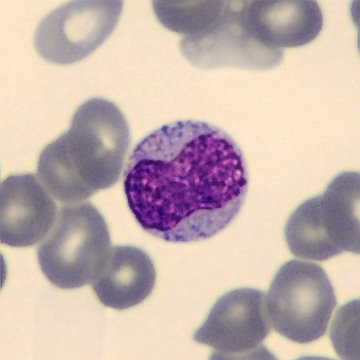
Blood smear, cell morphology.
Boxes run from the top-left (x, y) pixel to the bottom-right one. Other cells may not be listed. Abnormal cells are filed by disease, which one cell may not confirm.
Metamyelocyte: (122, 115) to (253, 246)